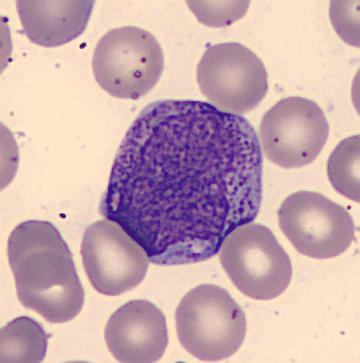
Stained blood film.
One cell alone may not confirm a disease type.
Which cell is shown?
The cell is a promyelocyte.